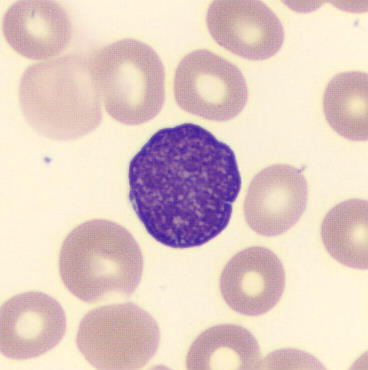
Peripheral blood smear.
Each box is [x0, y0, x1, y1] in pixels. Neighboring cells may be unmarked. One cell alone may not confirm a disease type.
Mantle cell lymphoma cell: [125, 122, 243, 250]